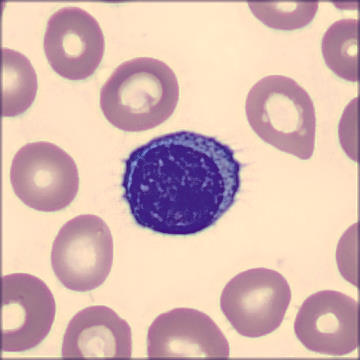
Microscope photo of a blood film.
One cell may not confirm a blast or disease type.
Lymphocyte.